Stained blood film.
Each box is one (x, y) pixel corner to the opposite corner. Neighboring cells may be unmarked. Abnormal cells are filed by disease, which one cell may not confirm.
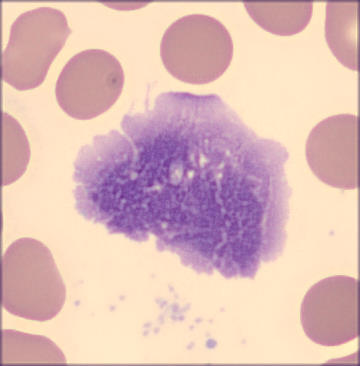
Lysed cell: (75, 91) to (289, 282)